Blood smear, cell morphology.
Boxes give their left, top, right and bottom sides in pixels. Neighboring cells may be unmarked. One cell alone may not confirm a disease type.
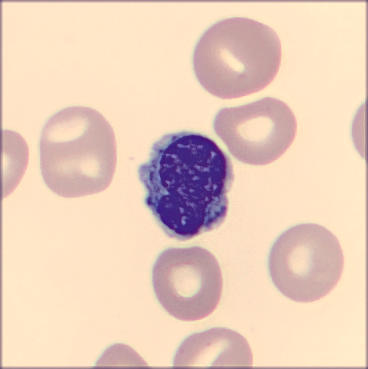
left=138, top=127, right=231, bottom=240: erythroblast